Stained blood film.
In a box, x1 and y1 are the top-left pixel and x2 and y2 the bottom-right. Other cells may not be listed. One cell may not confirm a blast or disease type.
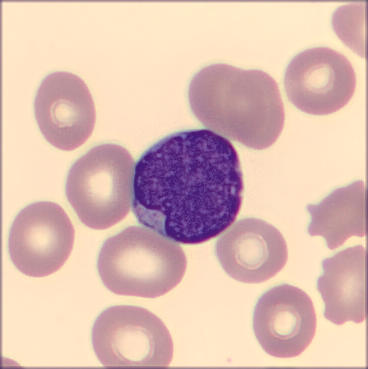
Lymphoblast: x1=129 y1=126 x2=244 y2=246